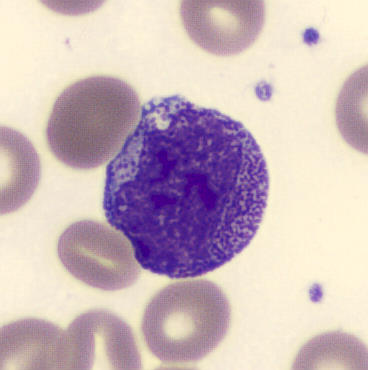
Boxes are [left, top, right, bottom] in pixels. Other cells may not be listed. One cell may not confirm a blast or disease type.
Microscope photo of a blood film.
Promyelocyte: [98, 92, 274, 281]